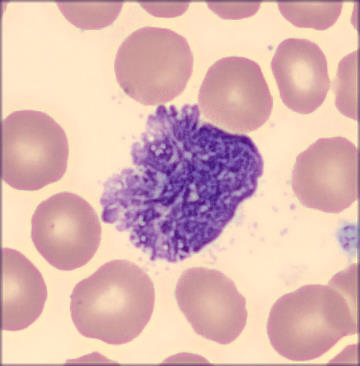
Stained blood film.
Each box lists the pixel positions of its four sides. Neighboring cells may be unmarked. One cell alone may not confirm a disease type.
Lysed cell: left=98, top=103, right=264, bottom=265